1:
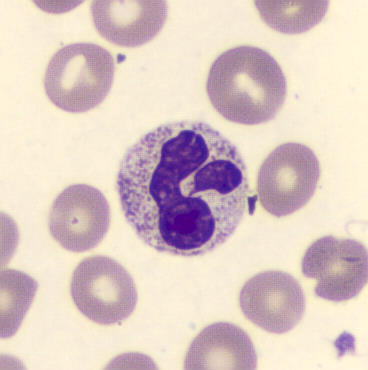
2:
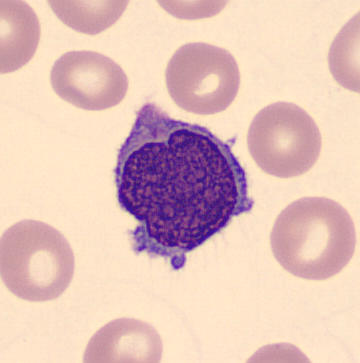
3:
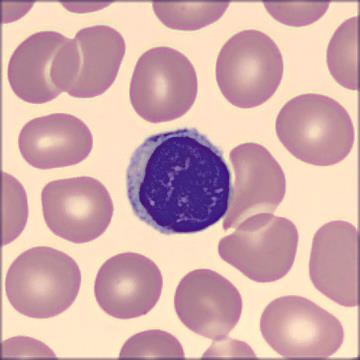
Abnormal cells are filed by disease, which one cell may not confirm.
Separate pictures from peripheral blood smears.
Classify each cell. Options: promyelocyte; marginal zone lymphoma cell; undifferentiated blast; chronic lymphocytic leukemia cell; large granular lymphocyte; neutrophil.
1: neutrophil
2: marginal zone lymphoma cell
3: chronic lymphocytic leukemia cell